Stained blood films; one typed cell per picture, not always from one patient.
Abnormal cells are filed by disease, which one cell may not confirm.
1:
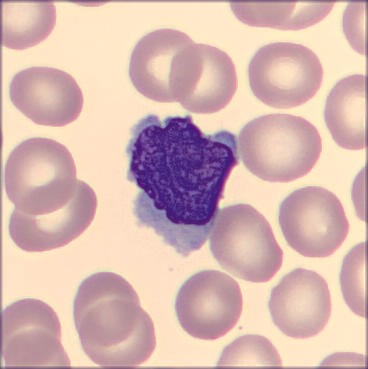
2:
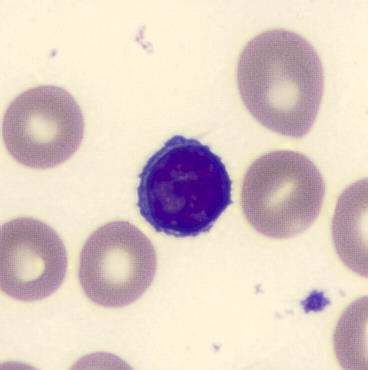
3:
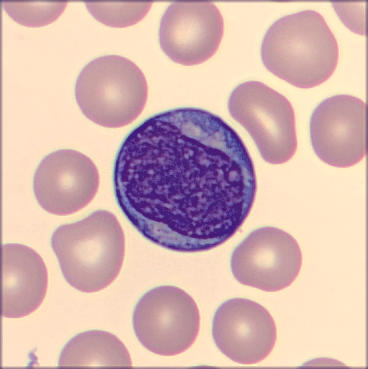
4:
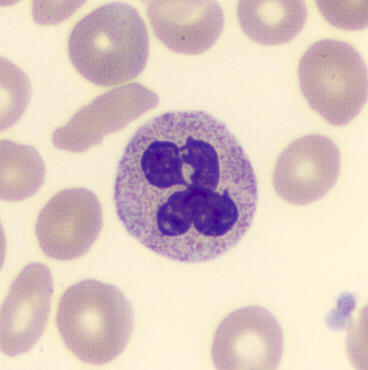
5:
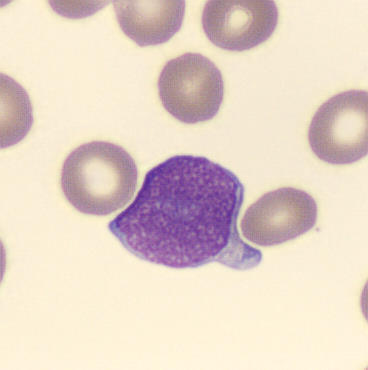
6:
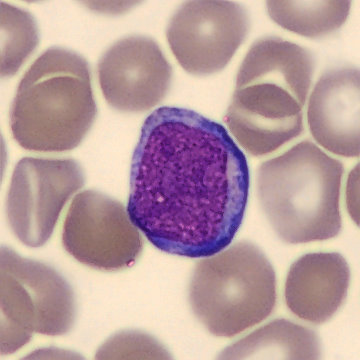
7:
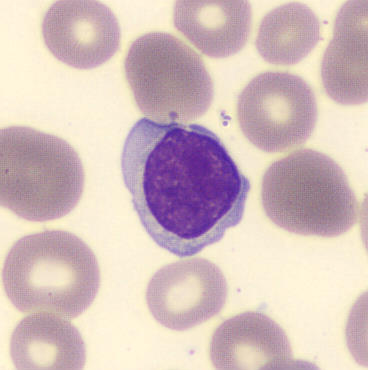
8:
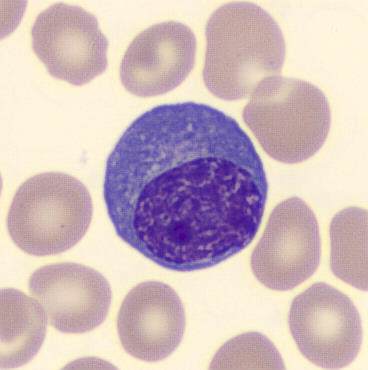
1: Sézary cell
2: lymphocyte
3: hyperbasophilic/activated lymphocyte
4: neutrophil
5: undifferentiated blast
6: undifferentiated blast
7: lymphocyte
8: hyperbasophilic/activated lymphocyte